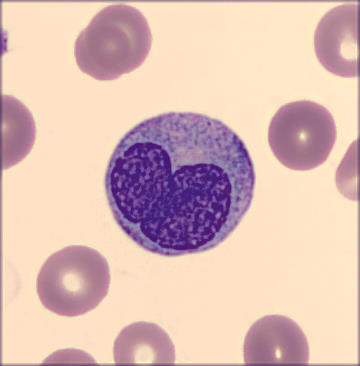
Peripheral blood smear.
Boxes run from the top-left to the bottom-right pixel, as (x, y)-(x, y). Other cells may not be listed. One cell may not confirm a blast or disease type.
(101, 109)-(255, 259): monocyte